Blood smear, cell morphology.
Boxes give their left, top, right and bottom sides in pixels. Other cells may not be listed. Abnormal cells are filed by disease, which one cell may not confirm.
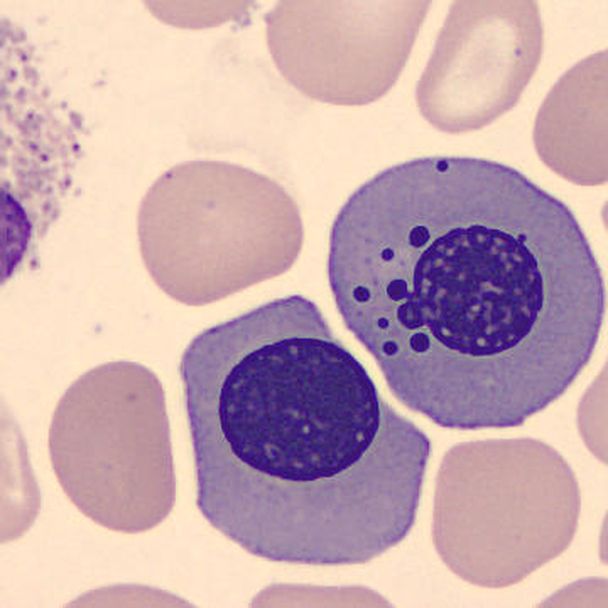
Erythroblast: left=179, top=294, right=427, bottom=567
Erythroblast: left=324, top=152, right=607, bottom=433